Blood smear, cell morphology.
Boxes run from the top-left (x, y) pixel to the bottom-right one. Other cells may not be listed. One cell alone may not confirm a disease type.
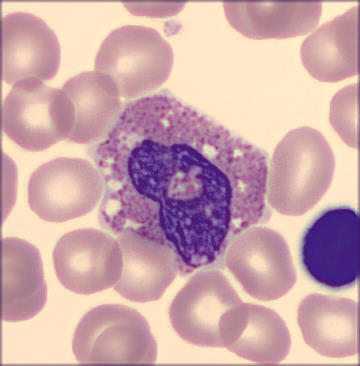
(91, 90) to (268, 277): eosinophil